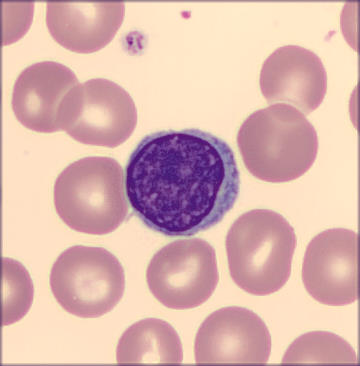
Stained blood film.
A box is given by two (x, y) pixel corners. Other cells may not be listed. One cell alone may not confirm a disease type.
Lymphocyte: (125, 125)-(238, 238)